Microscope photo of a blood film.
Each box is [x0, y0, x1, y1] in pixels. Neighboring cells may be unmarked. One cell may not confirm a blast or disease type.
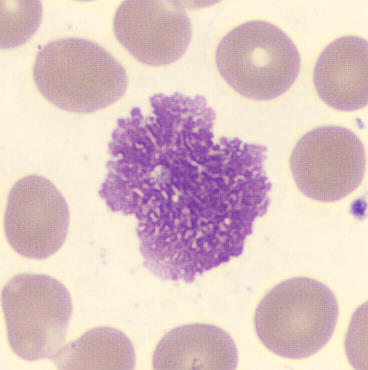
[99, 88, 271, 287]: lysed cell